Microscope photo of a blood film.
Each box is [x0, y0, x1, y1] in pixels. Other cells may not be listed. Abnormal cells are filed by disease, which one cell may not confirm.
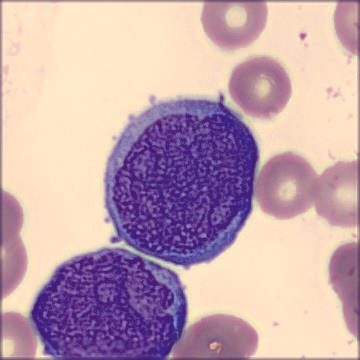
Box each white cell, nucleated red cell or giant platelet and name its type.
Undifferentiated blast: [15, 251, 193, 358]
Undifferentiated blast: [101, 95, 262, 269]